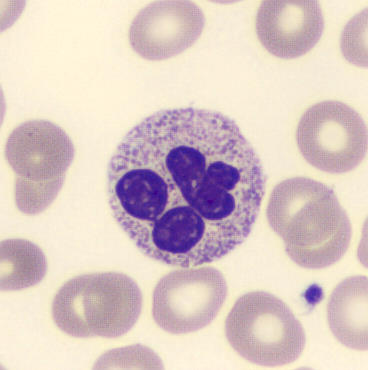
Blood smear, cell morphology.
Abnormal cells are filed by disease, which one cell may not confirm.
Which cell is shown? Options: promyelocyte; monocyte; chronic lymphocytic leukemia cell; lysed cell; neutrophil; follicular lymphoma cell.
Neutrophil.